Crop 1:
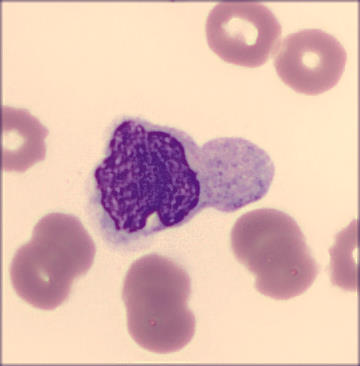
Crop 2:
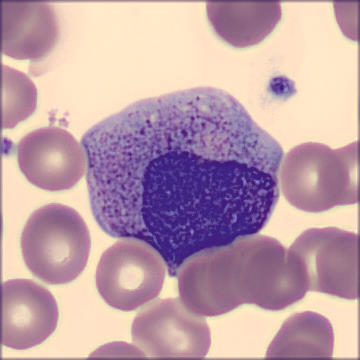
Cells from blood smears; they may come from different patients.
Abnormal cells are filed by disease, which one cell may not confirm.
Crop 1: monocyte
Crop 2: acute promyelocytic leukemia (AML-M3) cell